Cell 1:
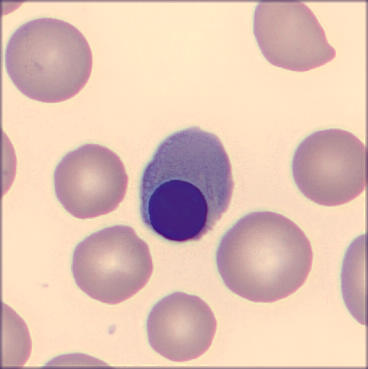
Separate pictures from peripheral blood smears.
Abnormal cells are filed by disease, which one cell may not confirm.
Erythroblast.
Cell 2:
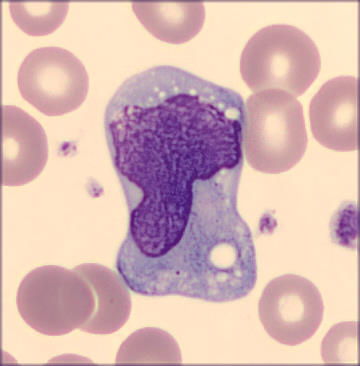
Monocyte.
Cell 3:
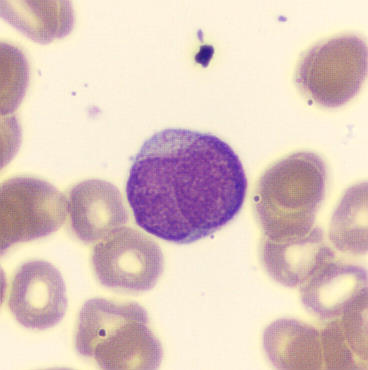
Acute promyelocytic leukemia (AML-M3) cell.